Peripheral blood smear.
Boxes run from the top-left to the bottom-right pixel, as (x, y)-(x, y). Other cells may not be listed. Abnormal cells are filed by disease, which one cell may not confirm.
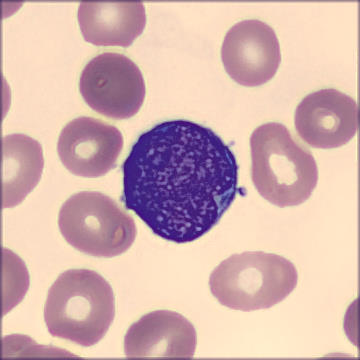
Undifferentiated blast: (121, 117)-(240, 244)